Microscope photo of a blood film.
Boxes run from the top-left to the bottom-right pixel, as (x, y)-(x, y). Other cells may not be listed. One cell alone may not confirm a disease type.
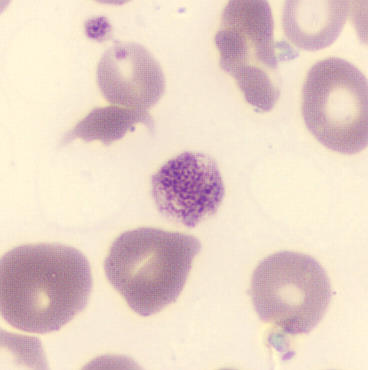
(148, 150)-(228, 228): giant platelet